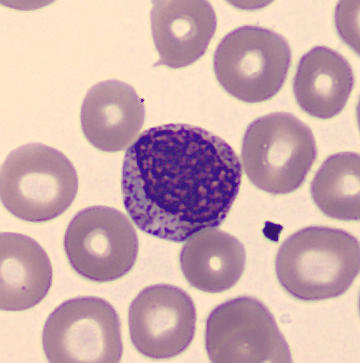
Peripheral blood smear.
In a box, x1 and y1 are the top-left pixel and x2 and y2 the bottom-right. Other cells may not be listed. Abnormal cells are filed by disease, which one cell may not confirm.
x1=118 y1=121 x2=242 y2=243: myelocyte